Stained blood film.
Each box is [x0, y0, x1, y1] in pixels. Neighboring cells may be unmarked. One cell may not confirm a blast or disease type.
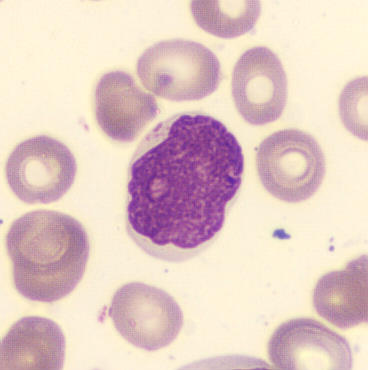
[121, 109, 247, 265]: lymphoblast